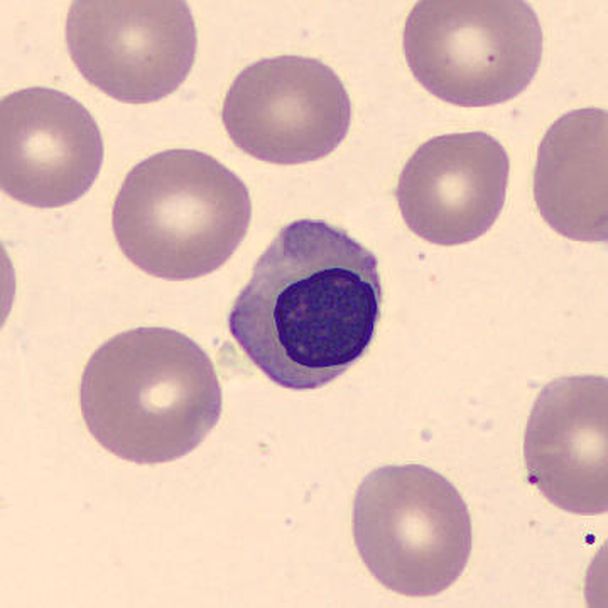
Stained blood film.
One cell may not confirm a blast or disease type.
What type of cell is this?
Erythroblast.